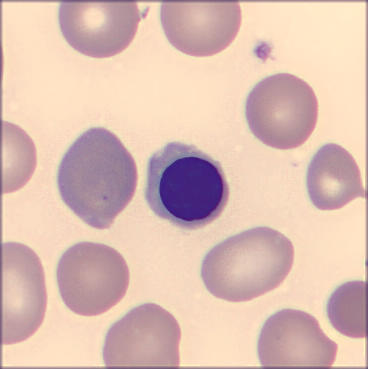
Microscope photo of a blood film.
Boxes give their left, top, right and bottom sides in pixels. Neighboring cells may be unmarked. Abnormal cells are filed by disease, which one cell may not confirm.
Erythroblast: left=141, top=138, right=229, bottom=228